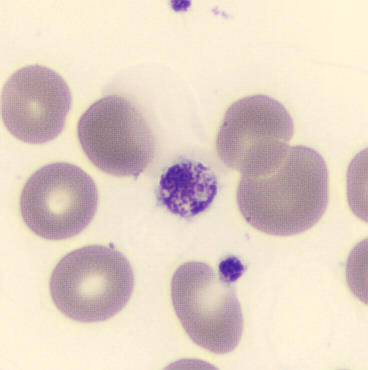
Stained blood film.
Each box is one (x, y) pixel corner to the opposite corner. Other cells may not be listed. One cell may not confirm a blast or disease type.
Giant platelet: (146, 147) to (226, 217)